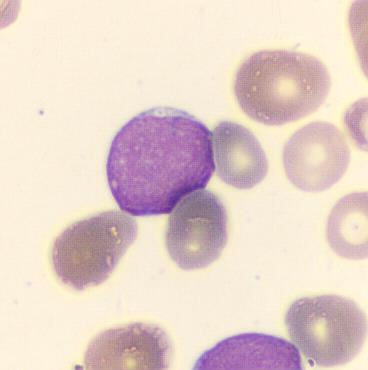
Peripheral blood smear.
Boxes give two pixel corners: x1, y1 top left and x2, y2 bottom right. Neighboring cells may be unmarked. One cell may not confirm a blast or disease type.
Lymphoblast: x1=104 y1=101 x2=215 y2=216